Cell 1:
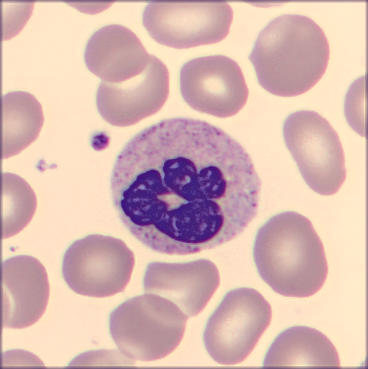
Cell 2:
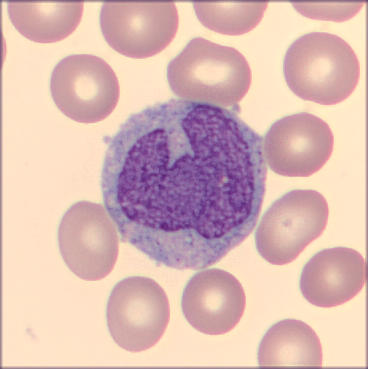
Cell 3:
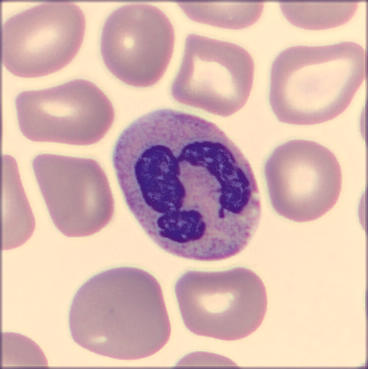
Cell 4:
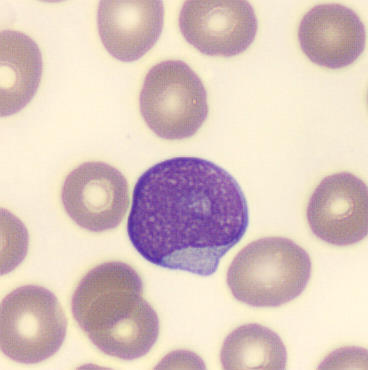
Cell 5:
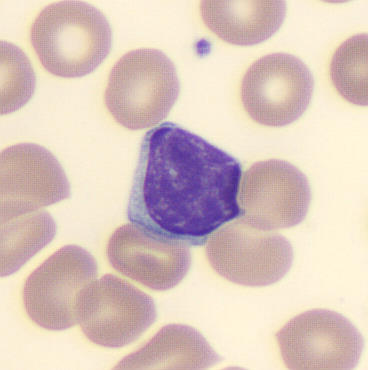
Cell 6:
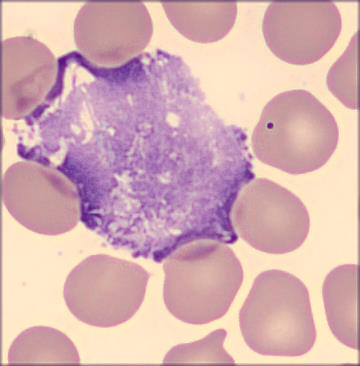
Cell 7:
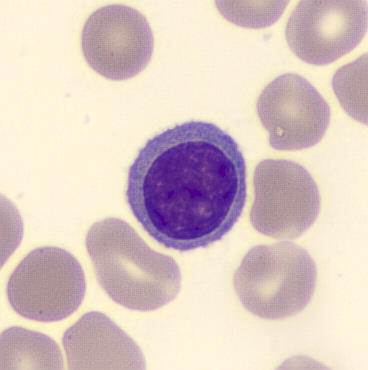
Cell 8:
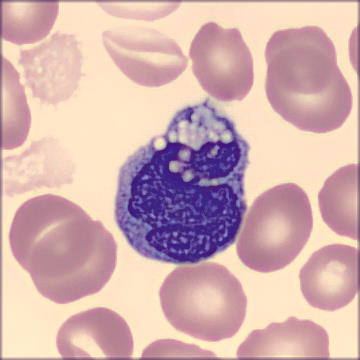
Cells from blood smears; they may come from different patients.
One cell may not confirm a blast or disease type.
Cell 1: neutrophil
Cell 2: monocyte
Cell 3: neutrophil
Cell 4: undifferentiated blast
Cell 5: chronic lymphocytic leukemia cell
Cell 6: lysed cell
Cell 7: lymphocyte
Cell 8: monocyte